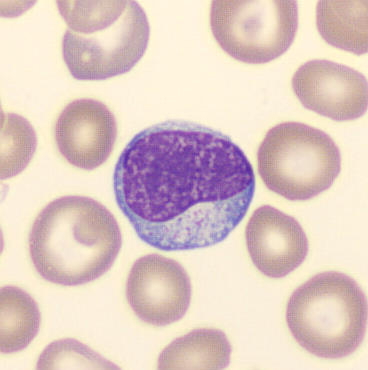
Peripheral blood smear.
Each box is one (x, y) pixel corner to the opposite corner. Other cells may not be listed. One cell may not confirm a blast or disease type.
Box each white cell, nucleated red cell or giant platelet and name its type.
Hyperbasophilic/activated lymphocyte: (110, 116) to (258, 254)